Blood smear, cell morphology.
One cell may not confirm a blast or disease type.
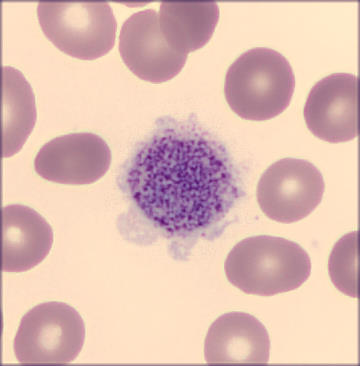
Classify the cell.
Giant platelet.